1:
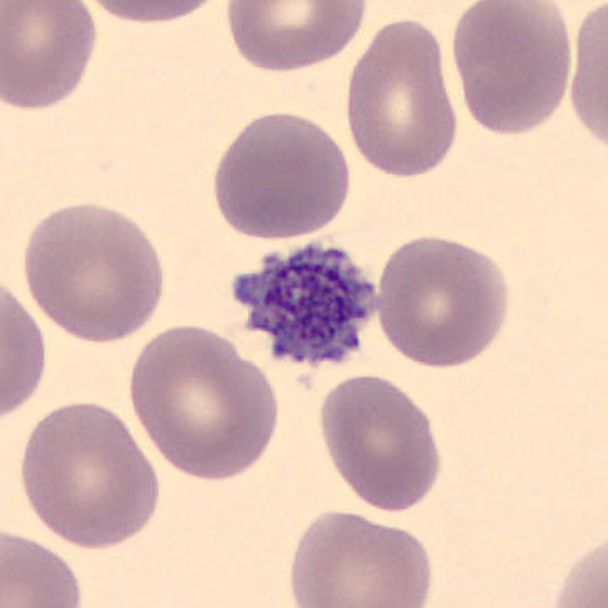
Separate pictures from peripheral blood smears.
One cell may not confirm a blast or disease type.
Giant platelet.
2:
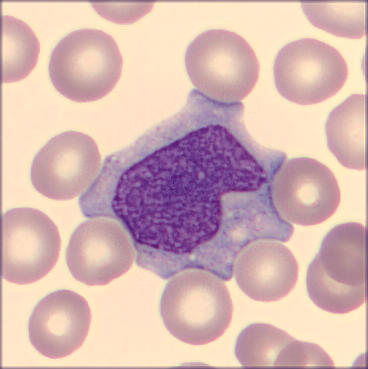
Monocyte.
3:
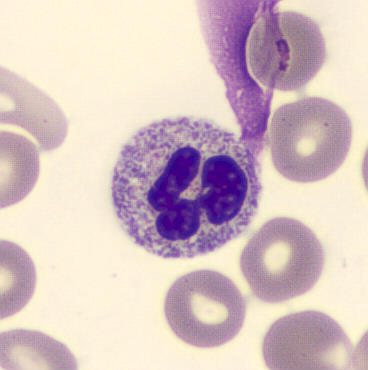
Neutrophil.